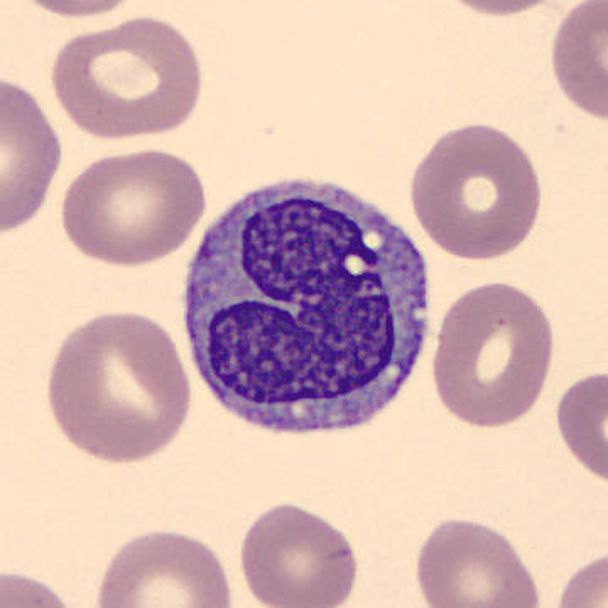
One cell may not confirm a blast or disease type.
Peripheral blood smear.
This is a monoblast.